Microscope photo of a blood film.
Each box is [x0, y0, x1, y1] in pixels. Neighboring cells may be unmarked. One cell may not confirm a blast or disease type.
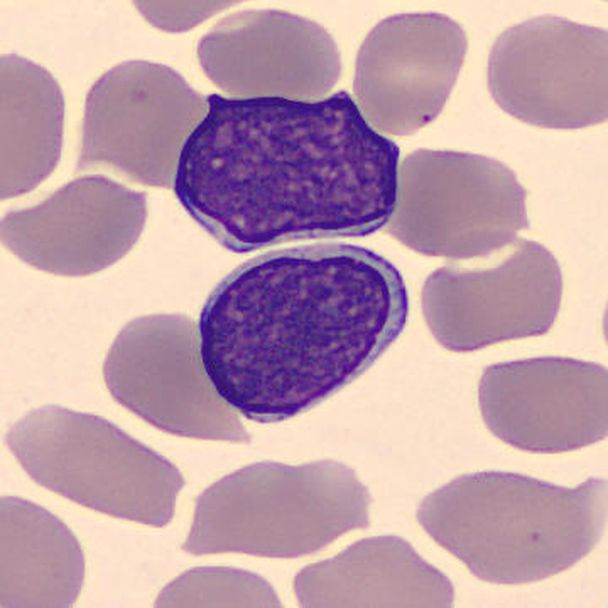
Marginal zone lymphoma cell: [171, 86, 402, 260]
Marginal zone lymphoma cell: [199, 238, 410, 424]